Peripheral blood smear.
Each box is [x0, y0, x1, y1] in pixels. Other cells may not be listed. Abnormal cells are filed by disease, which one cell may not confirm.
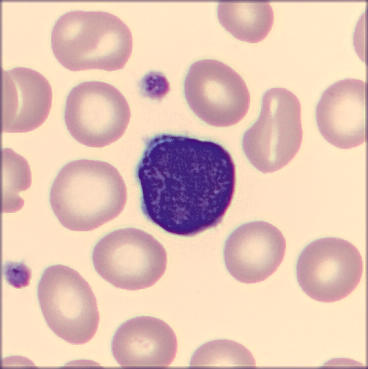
[133, 130, 237, 236]: lymphocyte